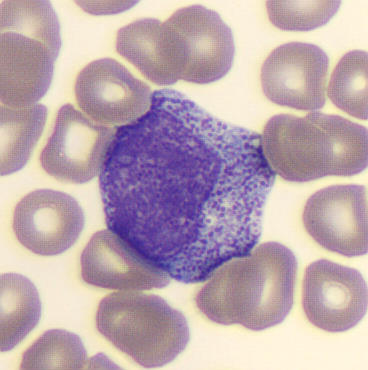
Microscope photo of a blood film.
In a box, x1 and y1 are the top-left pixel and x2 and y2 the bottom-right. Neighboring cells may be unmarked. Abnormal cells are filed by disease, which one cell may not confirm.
x1=93 y1=84 x2=279 y2=284: promyelocyte